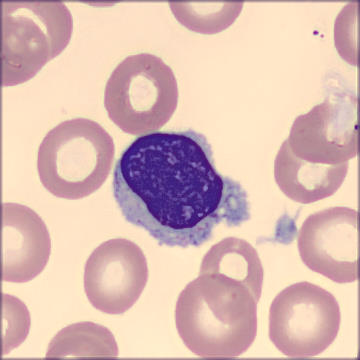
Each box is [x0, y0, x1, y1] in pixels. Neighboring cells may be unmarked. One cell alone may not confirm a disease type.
Blood smear, cell morphology.
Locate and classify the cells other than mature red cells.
Large granular lymphocyte: [113, 128, 224, 249]